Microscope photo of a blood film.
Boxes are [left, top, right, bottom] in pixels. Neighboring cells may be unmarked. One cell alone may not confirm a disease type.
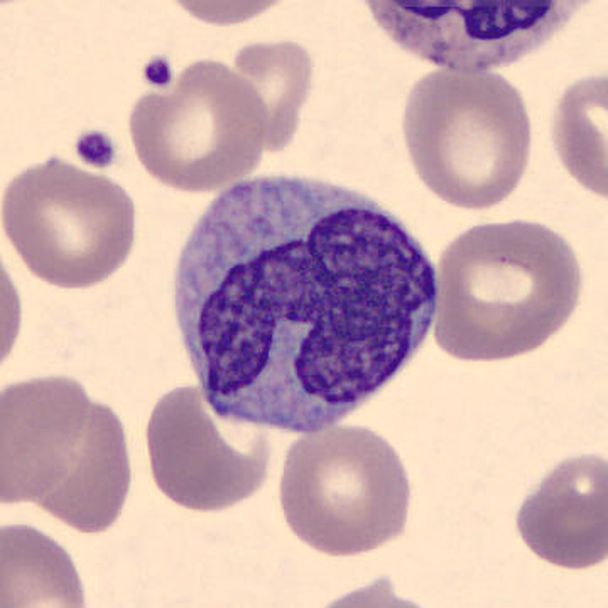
Monocyte: [172, 174, 439, 435]